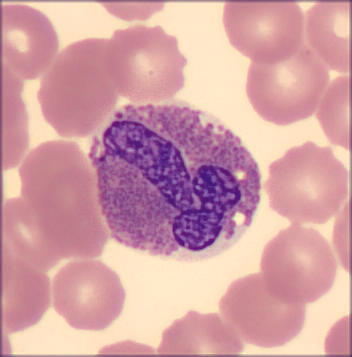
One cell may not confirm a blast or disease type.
Microscope photo of a blood film.
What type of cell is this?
This is an eosinophil.